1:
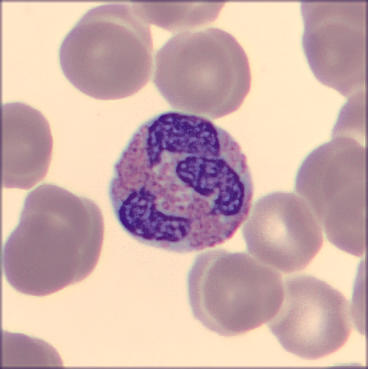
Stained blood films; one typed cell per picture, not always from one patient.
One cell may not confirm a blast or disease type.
Eosinophil.
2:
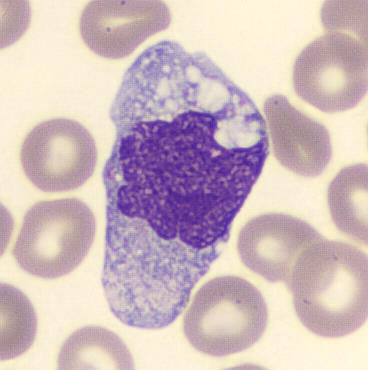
Monocyte.
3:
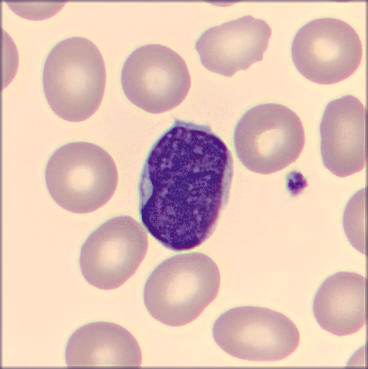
Chronic lymphocytic leukemia cell.
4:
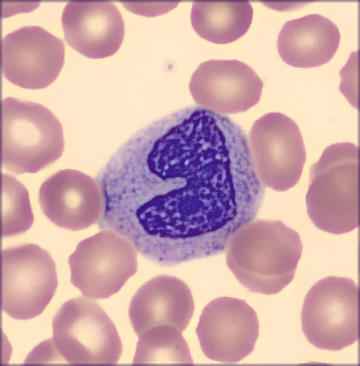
Metamyelocyte.
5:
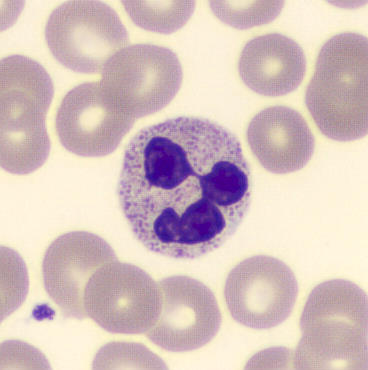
Neutrophil.
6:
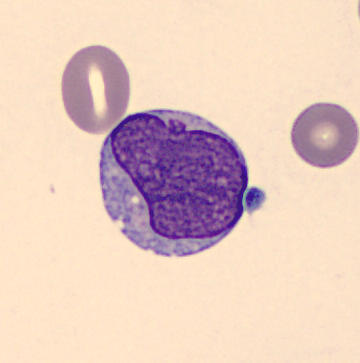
Lymphoblast.